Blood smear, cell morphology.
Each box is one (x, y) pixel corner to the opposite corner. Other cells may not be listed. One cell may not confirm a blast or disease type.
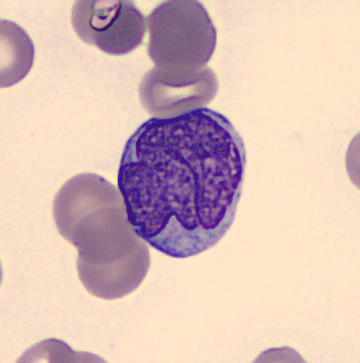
Lymphoblast: (115, 106) to (251, 260)